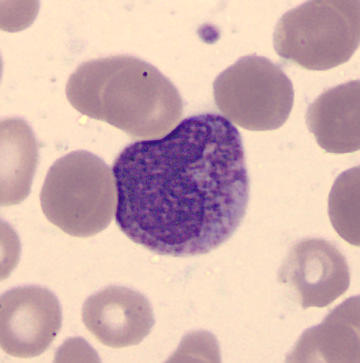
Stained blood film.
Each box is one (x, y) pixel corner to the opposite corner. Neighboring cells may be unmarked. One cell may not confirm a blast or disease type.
Metamyelocyte: (109, 112) to (252, 259)